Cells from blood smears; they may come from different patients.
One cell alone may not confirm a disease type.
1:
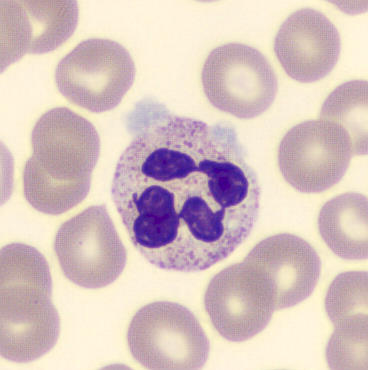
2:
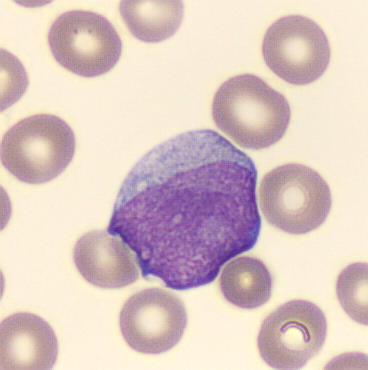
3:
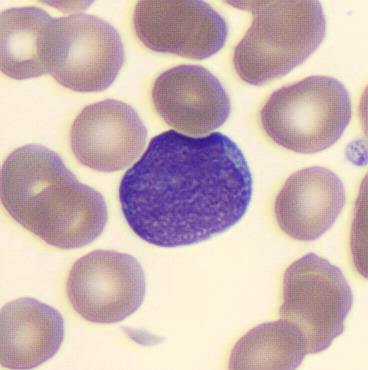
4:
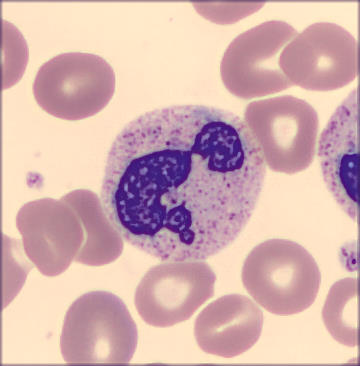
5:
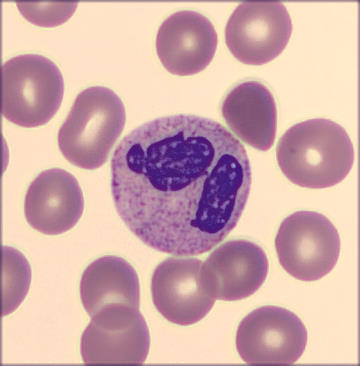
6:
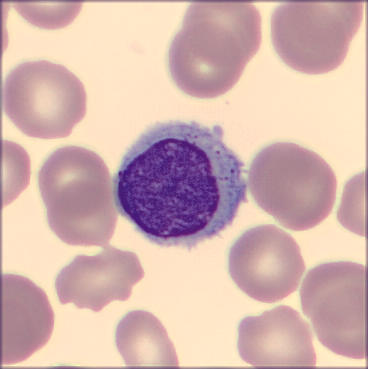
1: neutrophil
2: undifferentiated blast
3: undifferentiated blast
4: neutrophil
5: neutrophil
6: large granular lymphocyte